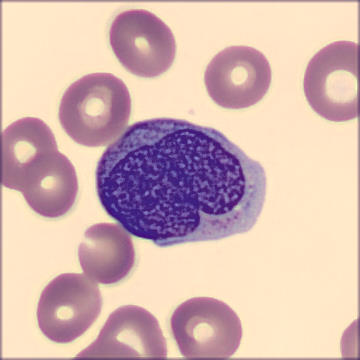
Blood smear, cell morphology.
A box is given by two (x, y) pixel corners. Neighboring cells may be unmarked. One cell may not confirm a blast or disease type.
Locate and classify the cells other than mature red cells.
Acute promyelocytic leukemia (AML-M3) cell: (92, 115)-(267, 250)